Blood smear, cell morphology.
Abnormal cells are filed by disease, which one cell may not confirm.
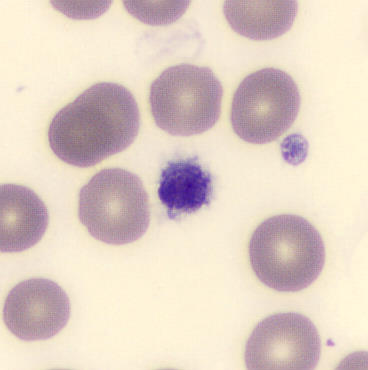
Cell type: giant platelet.